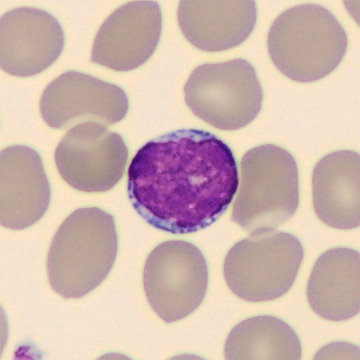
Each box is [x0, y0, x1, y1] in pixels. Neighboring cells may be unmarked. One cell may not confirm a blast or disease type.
Microscope photo of a blood film.
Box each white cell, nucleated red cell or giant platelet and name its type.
Chronic lymphocytic leukemia cell: [125, 123, 240, 235]